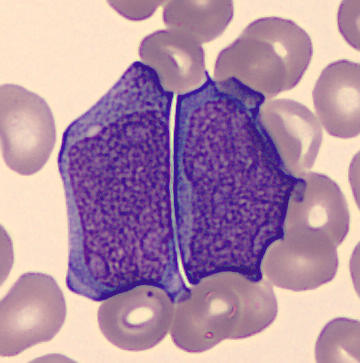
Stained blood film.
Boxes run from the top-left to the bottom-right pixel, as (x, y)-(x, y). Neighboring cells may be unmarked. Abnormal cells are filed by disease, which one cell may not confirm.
Myeloblast: (49, 53)-(184, 327)
Myeloblast: (179, 61)-(300, 309)